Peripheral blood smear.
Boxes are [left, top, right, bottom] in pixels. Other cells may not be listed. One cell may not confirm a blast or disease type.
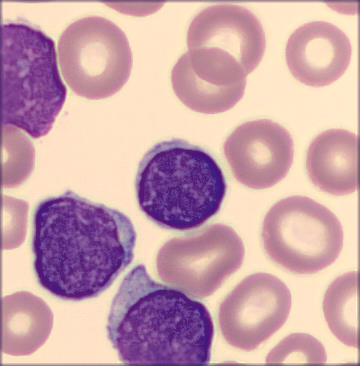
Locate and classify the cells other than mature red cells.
Chronic lymphocytic leukemia cell: [0, 14, 57, 111]
Chronic lymphocytic leukemia cell: [31, 191, 133, 299]
Chronic lymphocytic leukemia cell: [105, 264, 215, 365]
Chronic lymphocytic leukemia cell: [133, 136, 227, 231]
4 cells are marked: chronic lymphocytic leukemia cell (4).